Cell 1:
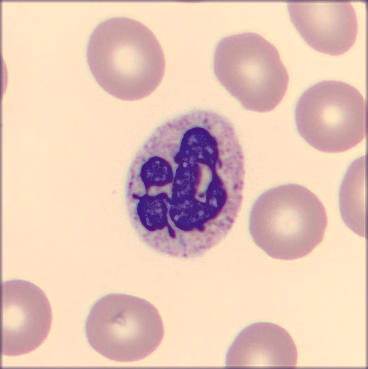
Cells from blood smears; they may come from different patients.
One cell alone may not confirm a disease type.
Neutrophil.
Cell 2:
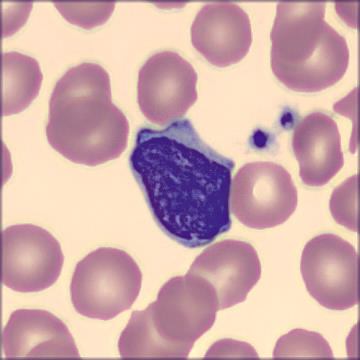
Chronic lymphocytic leukemia cell.
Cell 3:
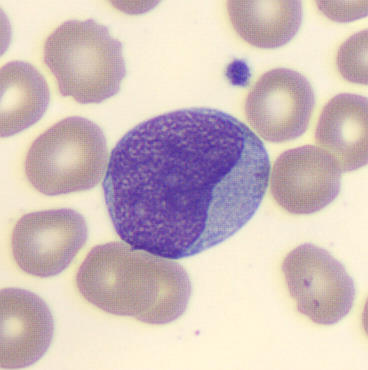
Myeloblast.
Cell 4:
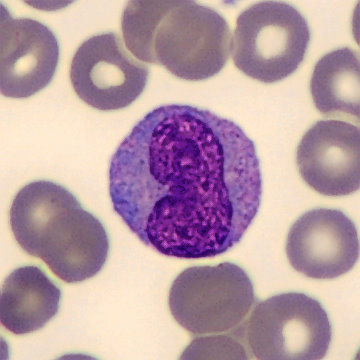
Monocyte.